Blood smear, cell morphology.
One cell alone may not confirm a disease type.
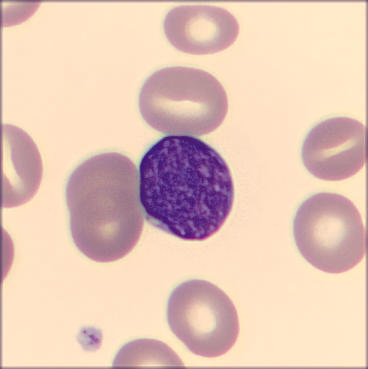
Cell type: lymphoblast.